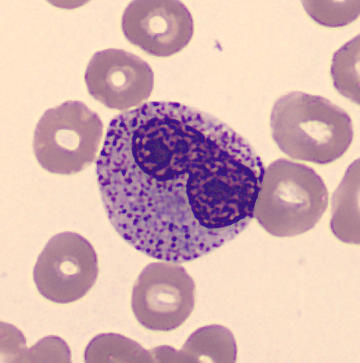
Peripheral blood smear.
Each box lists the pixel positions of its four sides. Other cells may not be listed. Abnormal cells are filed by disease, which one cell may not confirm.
left=94, top=96, right=263, bottom=266: metamyelocyte